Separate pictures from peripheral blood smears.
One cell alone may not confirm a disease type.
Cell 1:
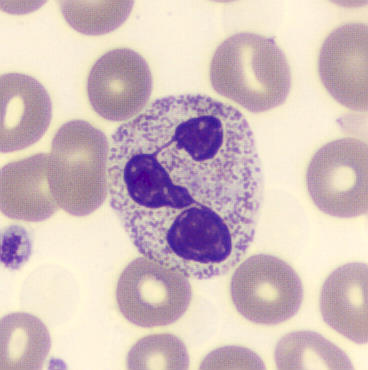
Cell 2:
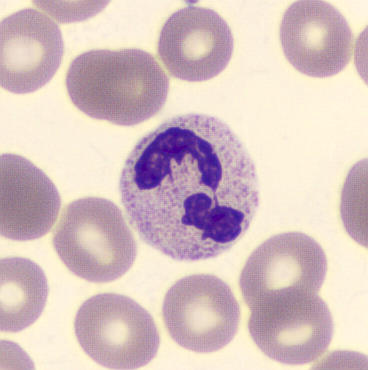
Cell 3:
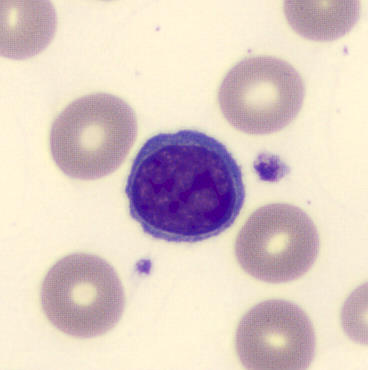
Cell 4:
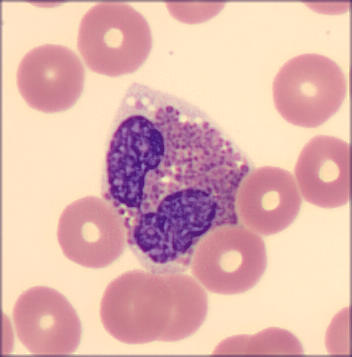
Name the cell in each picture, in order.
Cell 1: neutrophil
Cell 2: neutrophil
Cell 3: lymphocyte
Cell 4: eosinophil